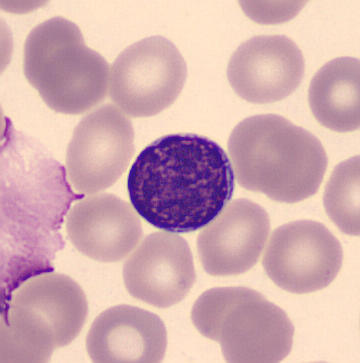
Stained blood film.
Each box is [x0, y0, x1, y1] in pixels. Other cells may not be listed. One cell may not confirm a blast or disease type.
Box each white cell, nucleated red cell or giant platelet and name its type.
Chronic lymphocytic leukemia cell: [125, 131, 235, 234]